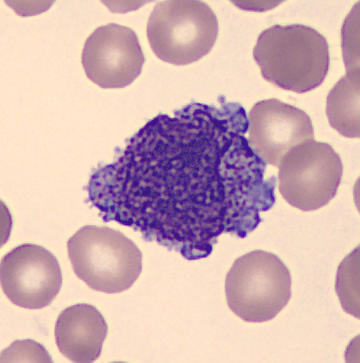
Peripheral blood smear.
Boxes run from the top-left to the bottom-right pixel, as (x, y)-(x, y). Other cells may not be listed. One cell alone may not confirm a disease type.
Promyelocyte: (84, 98)-(271, 262)